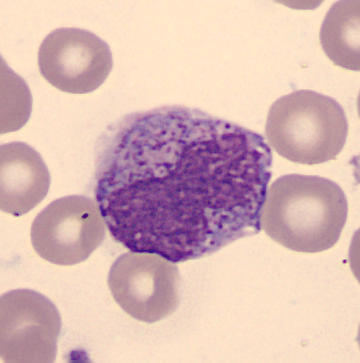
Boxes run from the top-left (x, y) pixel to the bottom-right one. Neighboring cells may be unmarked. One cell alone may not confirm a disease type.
Microscope photo of a blood film.
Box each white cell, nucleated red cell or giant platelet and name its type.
Metamyelocyte: (87, 103) to (268, 264)